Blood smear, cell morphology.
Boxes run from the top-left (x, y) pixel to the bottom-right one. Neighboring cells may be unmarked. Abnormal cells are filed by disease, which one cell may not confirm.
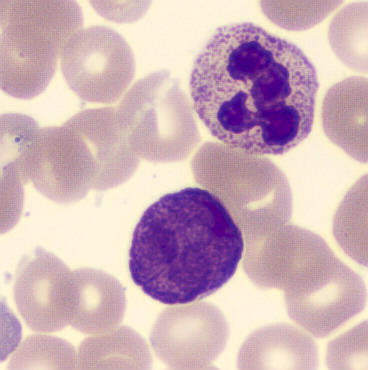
(127, 186) to (243, 305): follicular lymphoma cell
(185, 13) to (308, 166): neutrophil